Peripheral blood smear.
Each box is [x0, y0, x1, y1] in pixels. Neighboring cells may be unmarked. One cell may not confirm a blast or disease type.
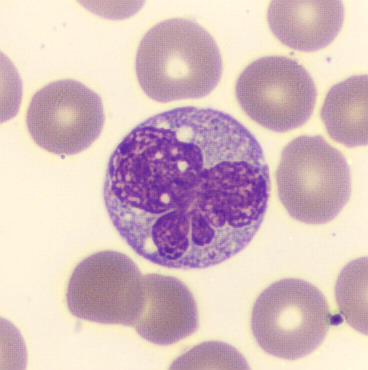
[99, 103, 274, 272]: monocyte